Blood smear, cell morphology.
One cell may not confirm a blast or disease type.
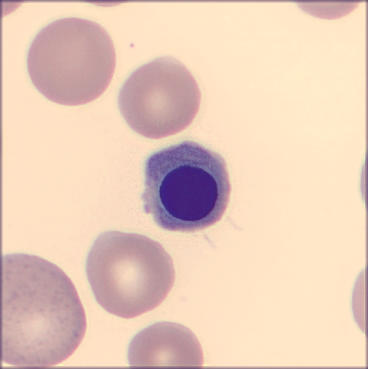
Cell type: erythroblast.